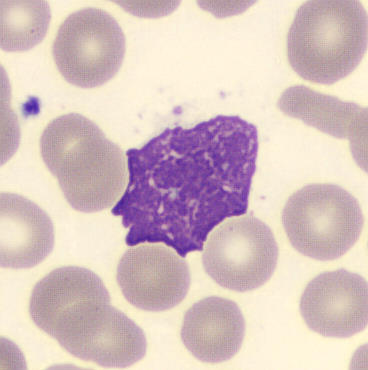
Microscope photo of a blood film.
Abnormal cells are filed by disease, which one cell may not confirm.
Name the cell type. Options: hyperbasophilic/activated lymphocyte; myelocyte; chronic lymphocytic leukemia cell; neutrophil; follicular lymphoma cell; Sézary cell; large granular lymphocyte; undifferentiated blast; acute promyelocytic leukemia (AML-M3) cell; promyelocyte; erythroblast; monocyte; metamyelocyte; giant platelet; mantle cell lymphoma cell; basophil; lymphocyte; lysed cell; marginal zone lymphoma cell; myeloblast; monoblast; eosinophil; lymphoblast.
This is a lysed cell.